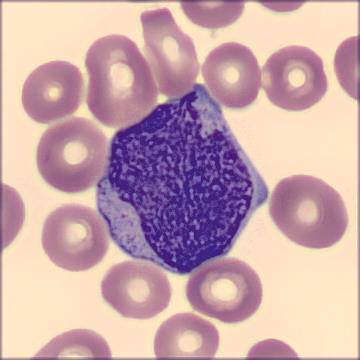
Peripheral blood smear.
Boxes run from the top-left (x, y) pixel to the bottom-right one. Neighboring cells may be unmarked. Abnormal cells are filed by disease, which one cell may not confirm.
Acute promyelocytic leukemia (AML-M3) cell: (95, 85) to (265, 278)